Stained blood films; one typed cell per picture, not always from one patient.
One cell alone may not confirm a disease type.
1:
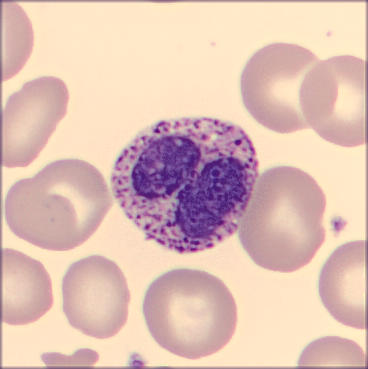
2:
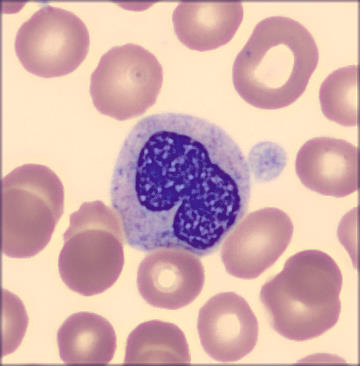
1: basophil
2: metamyelocyte